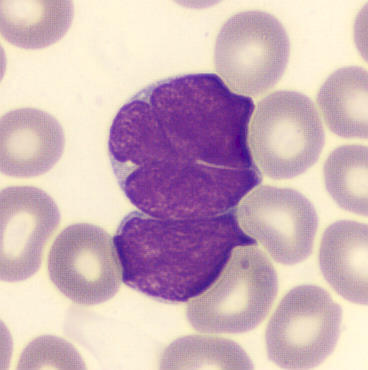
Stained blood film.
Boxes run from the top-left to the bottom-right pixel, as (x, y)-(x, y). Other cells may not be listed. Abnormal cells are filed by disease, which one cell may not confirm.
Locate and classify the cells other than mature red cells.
Marginal zone lymphoma cell: (100, 211)-(214, 296)
Mantle cell lymphoma cell: (104, 70)-(260, 218)